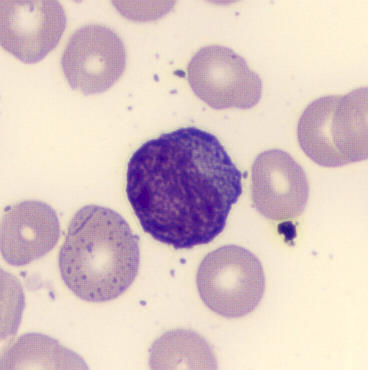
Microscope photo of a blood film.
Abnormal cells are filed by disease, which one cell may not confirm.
Lymphoblast.